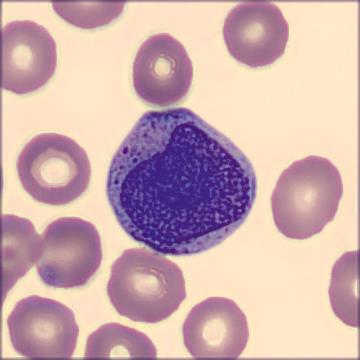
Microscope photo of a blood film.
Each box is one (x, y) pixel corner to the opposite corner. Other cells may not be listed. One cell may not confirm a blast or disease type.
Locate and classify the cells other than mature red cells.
Acute promyelocytic leukemia (AML-M3) cell: (104, 107) to (258, 257)